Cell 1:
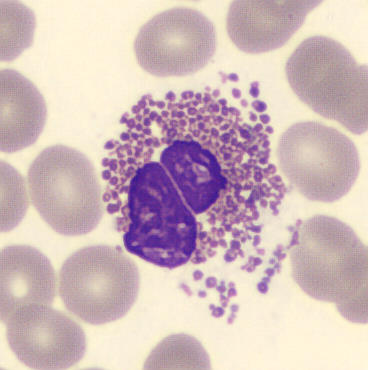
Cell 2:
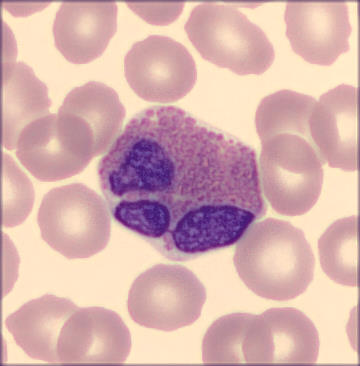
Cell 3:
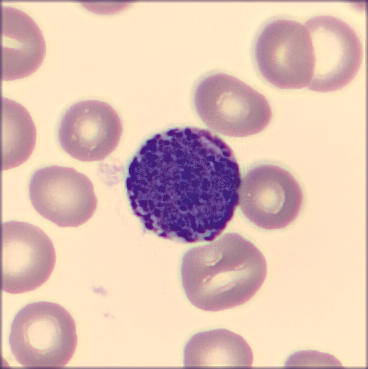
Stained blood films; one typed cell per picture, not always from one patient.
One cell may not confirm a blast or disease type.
Cell 1: eosinophil
Cell 2: eosinophil
Cell 3: basophil